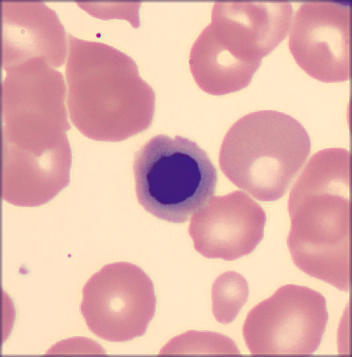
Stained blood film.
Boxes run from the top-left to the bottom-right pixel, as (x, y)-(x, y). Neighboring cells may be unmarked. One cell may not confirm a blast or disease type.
Erythroblast: (131, 133)-(217, 222)